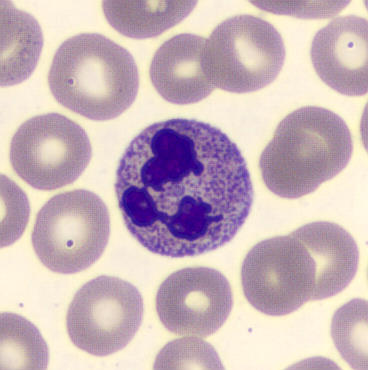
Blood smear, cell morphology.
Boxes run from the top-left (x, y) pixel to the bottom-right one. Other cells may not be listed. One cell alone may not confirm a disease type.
Neutrophil: (111, 115) to (255, 262)